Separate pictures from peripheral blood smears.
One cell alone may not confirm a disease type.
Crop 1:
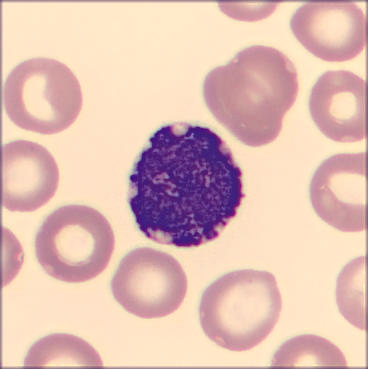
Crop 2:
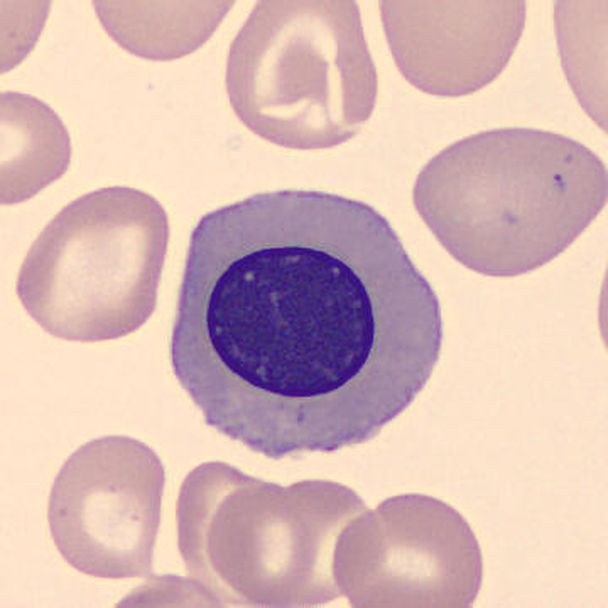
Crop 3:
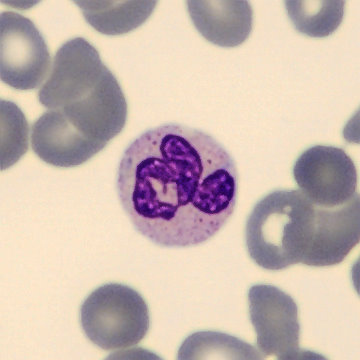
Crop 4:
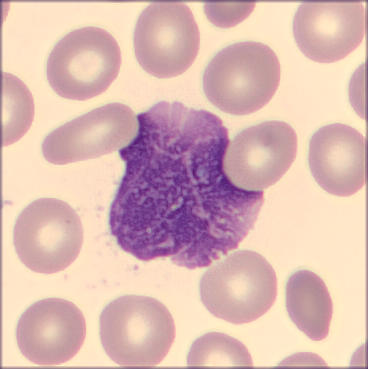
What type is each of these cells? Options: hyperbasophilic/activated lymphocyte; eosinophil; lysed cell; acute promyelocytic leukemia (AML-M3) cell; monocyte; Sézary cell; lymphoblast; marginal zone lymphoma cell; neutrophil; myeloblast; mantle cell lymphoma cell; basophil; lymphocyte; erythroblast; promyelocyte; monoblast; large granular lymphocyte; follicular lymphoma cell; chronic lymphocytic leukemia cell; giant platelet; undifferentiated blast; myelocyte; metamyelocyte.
Crop 1: basophil
Crop 2: erythroblast
Crop 3: neutrophil
Crop 4: lysed cell